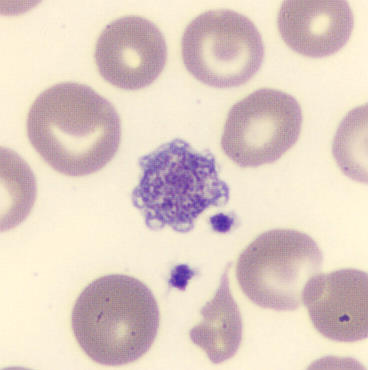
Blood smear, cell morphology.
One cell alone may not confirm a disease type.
Giant platelet.